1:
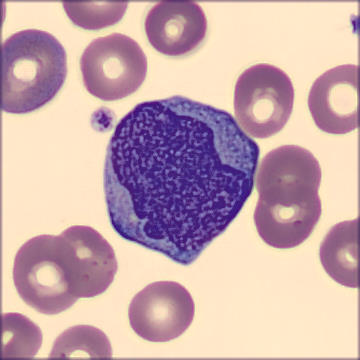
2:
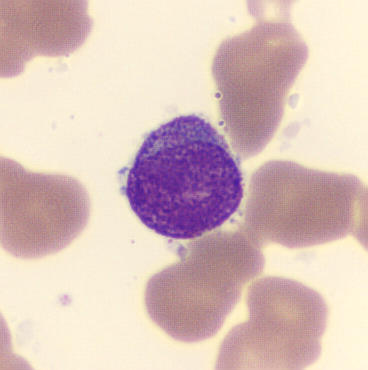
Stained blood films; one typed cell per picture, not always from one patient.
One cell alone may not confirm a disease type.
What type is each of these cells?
1: acute promyelocytic leukemia (AML-M3) cell
2: acute promyelocytic leukemia (AML-M3) cell